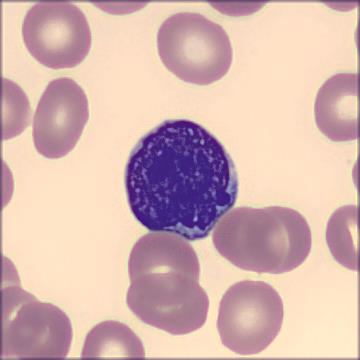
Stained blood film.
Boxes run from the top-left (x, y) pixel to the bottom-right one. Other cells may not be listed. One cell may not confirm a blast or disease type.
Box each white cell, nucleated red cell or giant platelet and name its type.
Undifferentiated blast: (124, 116) to (239, 241)